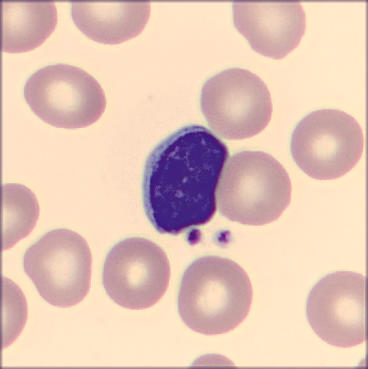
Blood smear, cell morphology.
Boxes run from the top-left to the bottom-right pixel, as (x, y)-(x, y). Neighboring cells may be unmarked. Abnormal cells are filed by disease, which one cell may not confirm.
Chronic lymphocytic leukemia cell: (140, 123)-(227, 233)